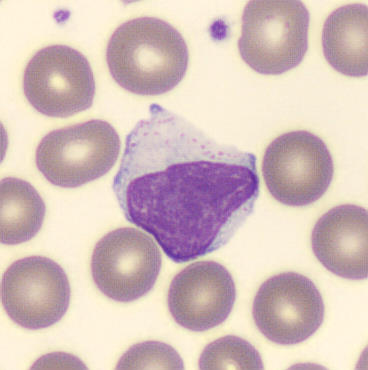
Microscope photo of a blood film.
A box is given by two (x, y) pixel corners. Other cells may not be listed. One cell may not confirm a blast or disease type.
Large granular lymphocyte: (112, 105)-(262, 263)